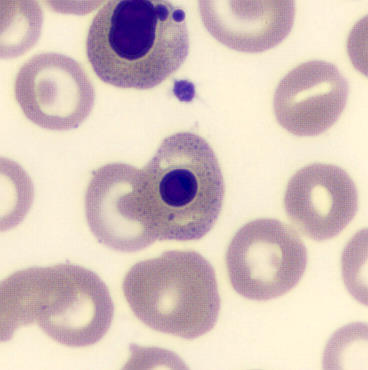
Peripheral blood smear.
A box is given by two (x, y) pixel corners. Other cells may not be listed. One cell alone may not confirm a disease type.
Erythroblast: (86, 0)-(189, 90)
Erythroblast: (138, 130)-(225, 241)